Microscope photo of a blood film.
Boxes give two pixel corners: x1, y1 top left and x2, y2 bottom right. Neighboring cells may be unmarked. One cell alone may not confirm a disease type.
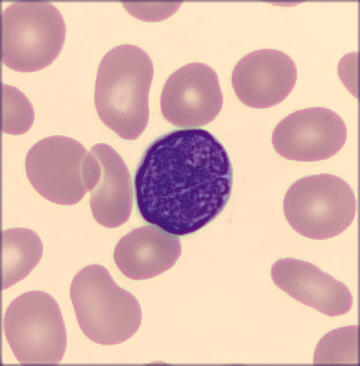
x1=132 y1=125 x2=234 y2=236: lymphoblast